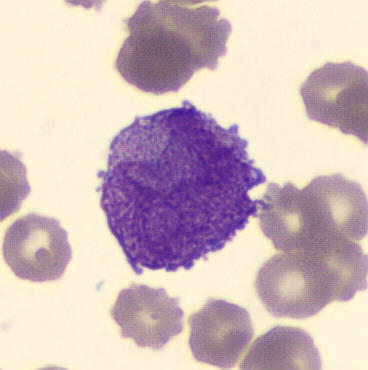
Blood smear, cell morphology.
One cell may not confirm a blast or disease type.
Acute promyelocytic leukemia (AML-M3) cell.